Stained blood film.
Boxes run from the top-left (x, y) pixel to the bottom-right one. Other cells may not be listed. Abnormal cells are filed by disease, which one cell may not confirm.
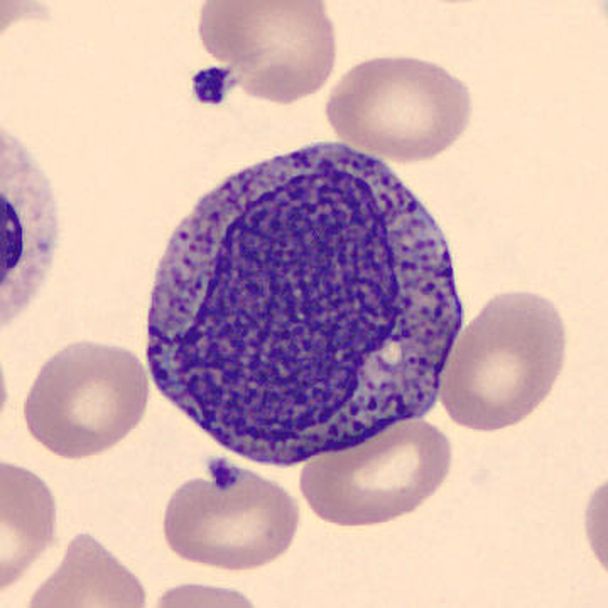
Promyelocyte: (143, 139) to (455, 474)